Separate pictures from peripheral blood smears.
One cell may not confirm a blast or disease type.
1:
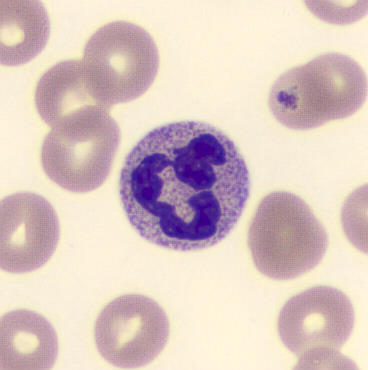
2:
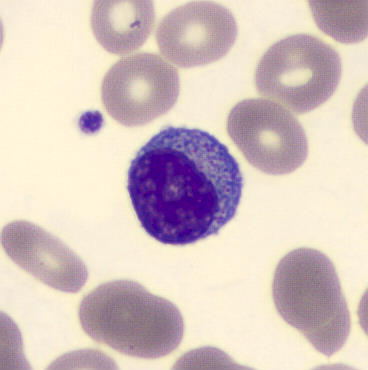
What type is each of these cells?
1: neutrophil
2: hyperbasophilic/activated lymphocyte